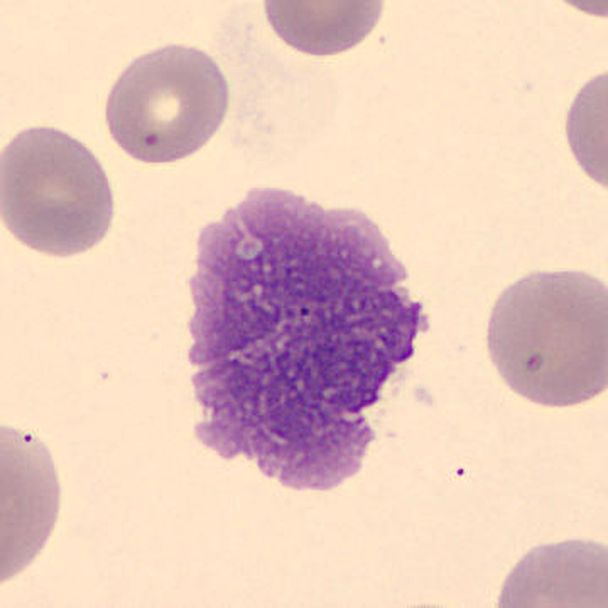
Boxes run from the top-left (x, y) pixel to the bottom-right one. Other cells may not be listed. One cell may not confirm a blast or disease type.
Microscope photo of a blood film.
Lysed cell: (183, 190) to (424, 490)